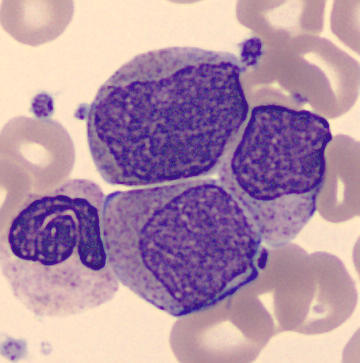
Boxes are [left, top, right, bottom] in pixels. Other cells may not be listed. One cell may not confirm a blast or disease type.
Blood smear, cell morphology.
3 cells are marked: myelocyte (3).
[86, 44, 247, 188]: myelocyte
[102, 176, 261, 316]: myelocyte
[225, 88, 330, 242]: myelocyte